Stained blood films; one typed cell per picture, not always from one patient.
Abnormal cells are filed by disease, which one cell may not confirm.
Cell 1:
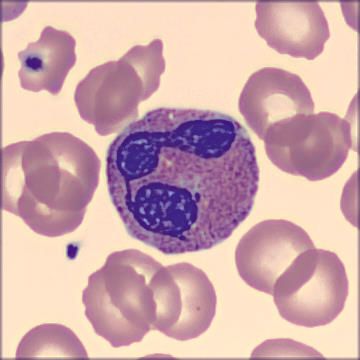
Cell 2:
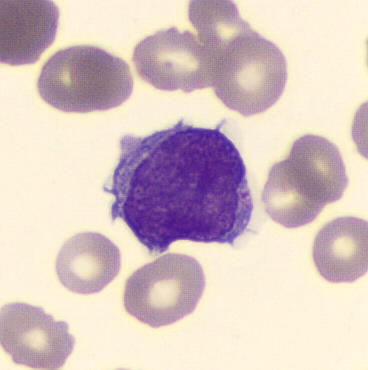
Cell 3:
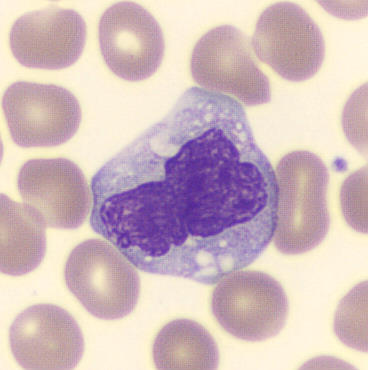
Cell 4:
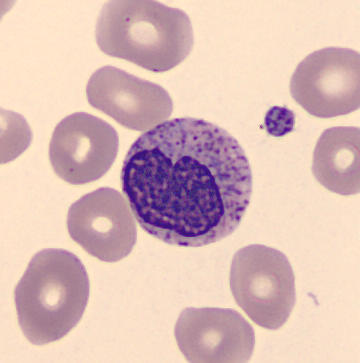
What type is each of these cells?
Cell 1: eosinophil
Cell 2: acute promyelocytic leukemia (AML-M3) cell
Cell 3: monocyte
Cell 4: metamyelocyte